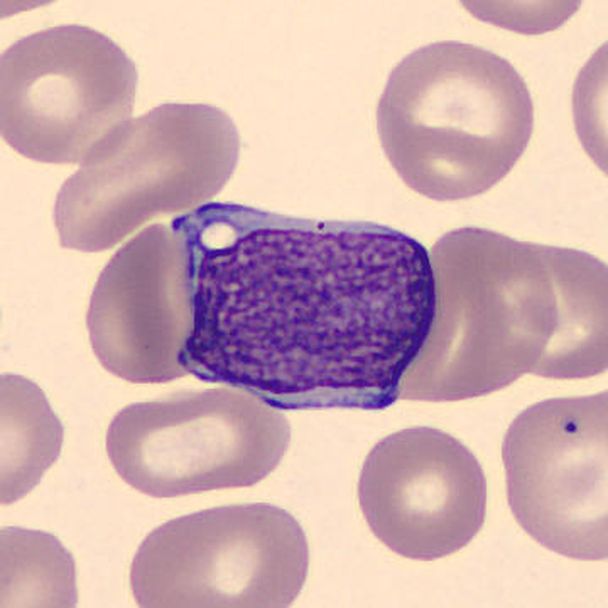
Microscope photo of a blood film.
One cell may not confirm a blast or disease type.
Myeloblast.